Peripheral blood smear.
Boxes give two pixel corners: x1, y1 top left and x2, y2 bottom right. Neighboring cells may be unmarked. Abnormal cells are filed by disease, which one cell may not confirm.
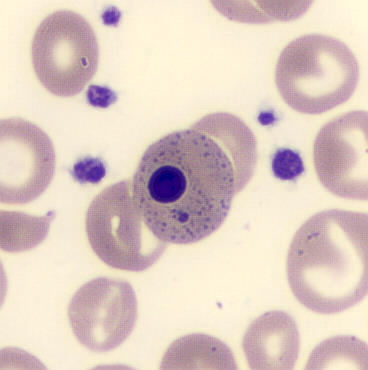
Erythroblast: x1=132 y1=127 x2=233 y2=246